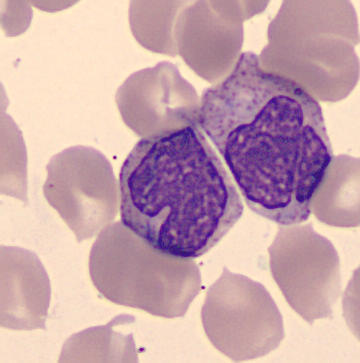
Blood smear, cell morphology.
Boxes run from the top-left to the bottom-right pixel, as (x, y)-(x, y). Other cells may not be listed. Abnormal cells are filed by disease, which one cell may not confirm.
(117, 123)-(242, 259): metamyelocyte
(199, 52)-(333, 228): metamyelocyte